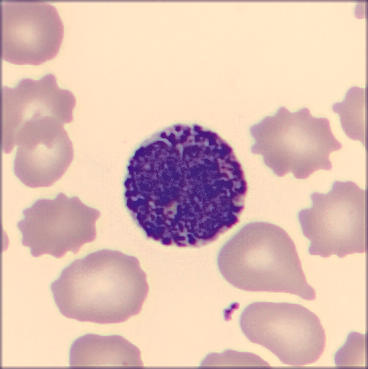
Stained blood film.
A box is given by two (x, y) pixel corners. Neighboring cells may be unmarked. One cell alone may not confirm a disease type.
(121, 121)-(248, 249): basophil